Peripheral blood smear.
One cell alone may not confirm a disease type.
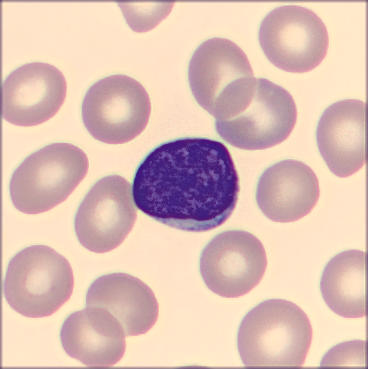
Cell type: chronic lymphocytic leukemia cell.